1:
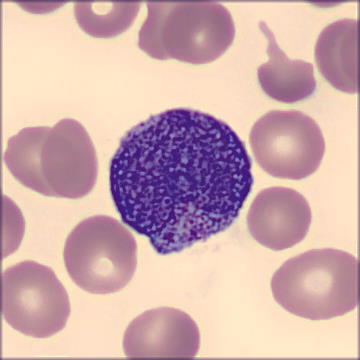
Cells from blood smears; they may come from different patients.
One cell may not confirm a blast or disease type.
Acute promyelocytic leukemia (AML-M3) cell.
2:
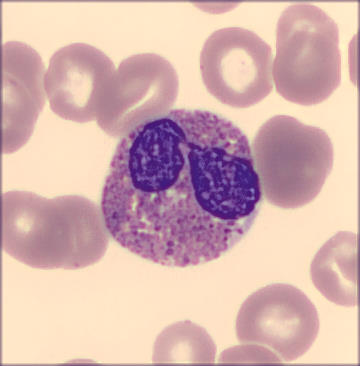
Eosinophil.
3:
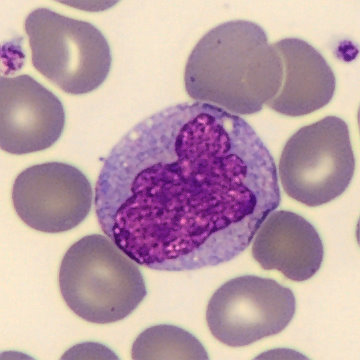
Monocyte.
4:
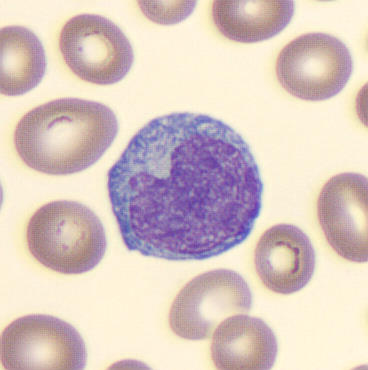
Hyperbasophilic/activated lymphocyte.
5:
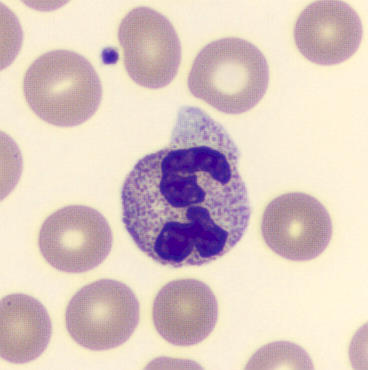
Neutrophil.
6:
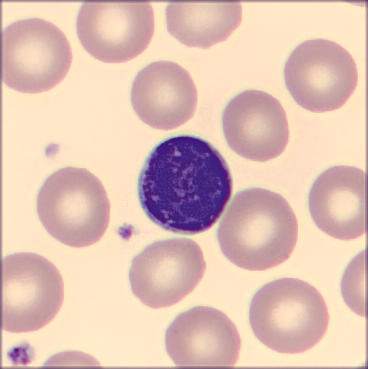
Chronic lymphocytic leukemia cell.
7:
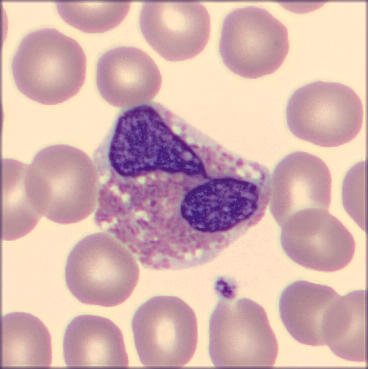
Eosinophil.
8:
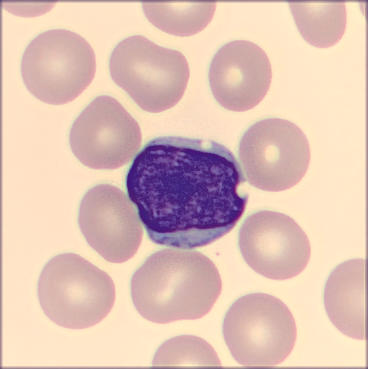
Chronic lymphocytic leukemia cell.